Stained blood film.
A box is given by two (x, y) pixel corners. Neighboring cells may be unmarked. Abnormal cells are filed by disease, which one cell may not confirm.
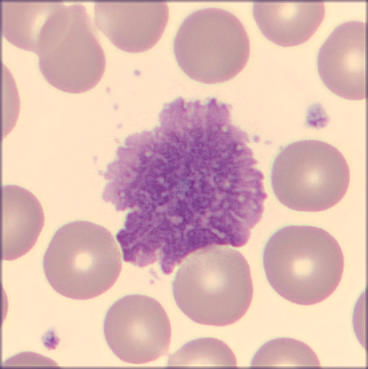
(102, 99)-(266, 275): lysed cell